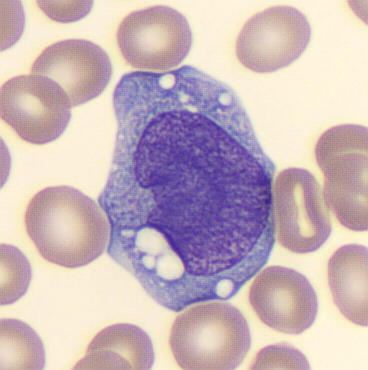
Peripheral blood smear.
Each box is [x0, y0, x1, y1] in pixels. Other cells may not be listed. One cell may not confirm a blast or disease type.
Monoblast: [93, 49, 280, 320]